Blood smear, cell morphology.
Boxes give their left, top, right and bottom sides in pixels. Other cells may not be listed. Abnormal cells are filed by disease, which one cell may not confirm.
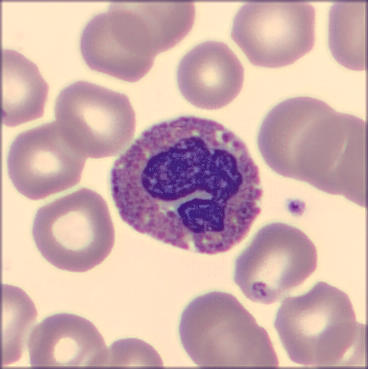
Eosinophil: left=107, top=114, right=263, bottom=257